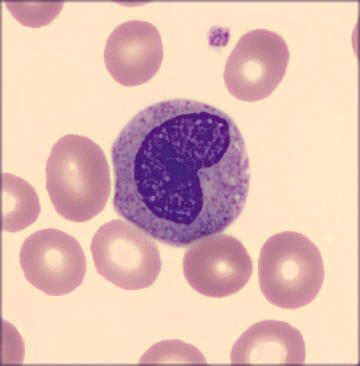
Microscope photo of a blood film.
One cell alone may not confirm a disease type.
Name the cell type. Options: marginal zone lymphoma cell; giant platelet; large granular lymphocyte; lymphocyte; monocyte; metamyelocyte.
The cell is a metamyelocyte.